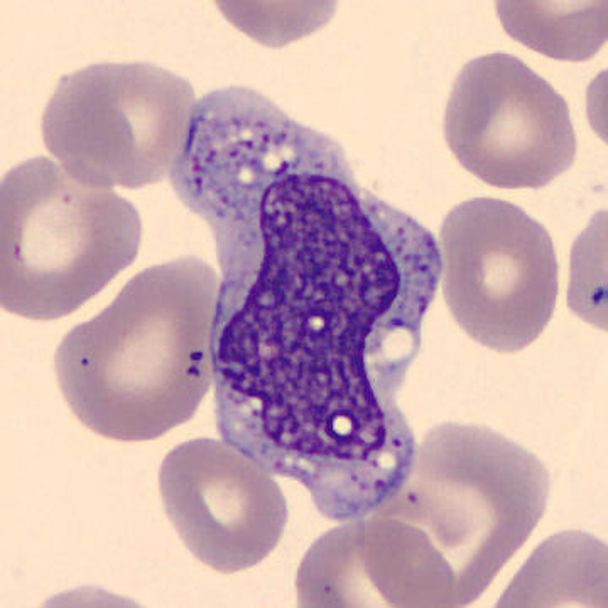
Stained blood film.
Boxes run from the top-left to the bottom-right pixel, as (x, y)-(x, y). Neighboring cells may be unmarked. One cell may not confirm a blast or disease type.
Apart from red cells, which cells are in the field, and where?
Large granular lymphocyte: (178, 81)-(442, 526)